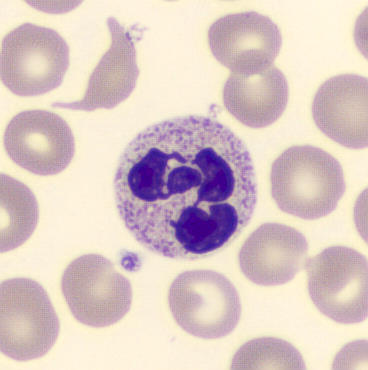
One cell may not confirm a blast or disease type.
Blood smear, cell morphology.
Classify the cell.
This is a neutrophil.